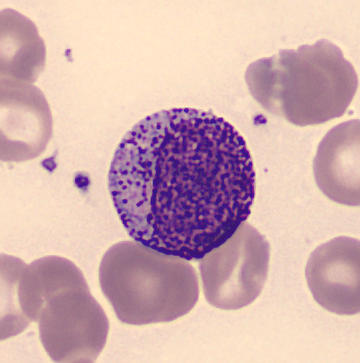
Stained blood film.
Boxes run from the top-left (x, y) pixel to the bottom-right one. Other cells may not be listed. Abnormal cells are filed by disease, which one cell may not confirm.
Myelocyte: (106, 105) to (257, 262)